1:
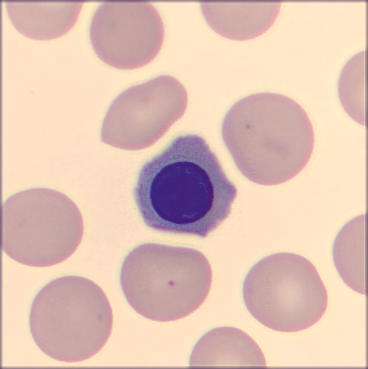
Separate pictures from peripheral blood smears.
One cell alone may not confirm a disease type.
Erythroblast.
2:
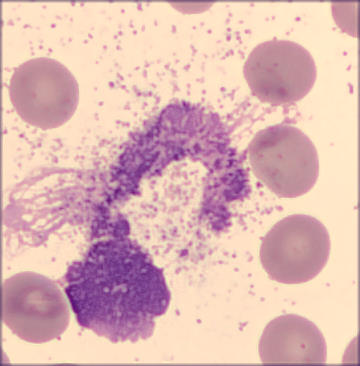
Lysed cell.
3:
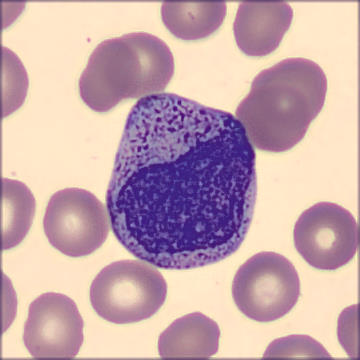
Acute promyelocytic leukemia (AML-M3) cell.
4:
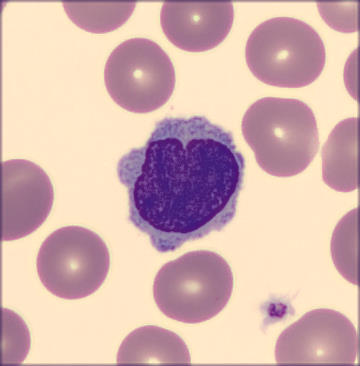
Follicular lymphoma cell.